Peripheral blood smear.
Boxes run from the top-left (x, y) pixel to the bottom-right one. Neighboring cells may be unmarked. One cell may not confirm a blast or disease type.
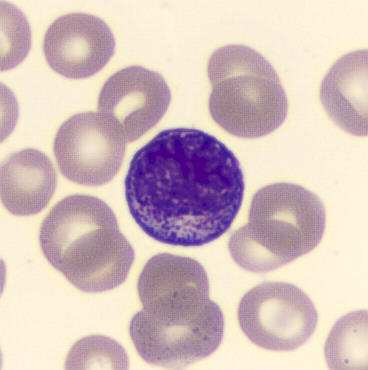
(122, 125) to (247, 249): promyelocyte